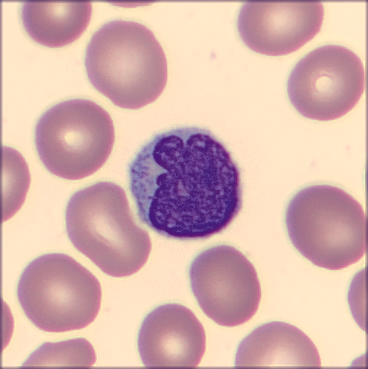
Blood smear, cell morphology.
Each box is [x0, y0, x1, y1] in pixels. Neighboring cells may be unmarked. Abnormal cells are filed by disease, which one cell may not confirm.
Lymphocyte: [128, 123, 242, 240]